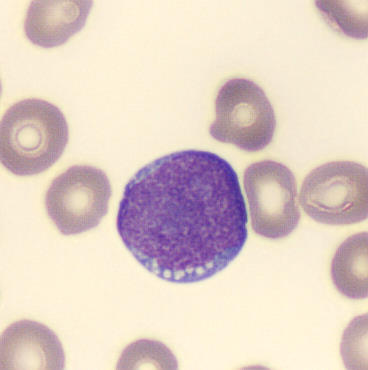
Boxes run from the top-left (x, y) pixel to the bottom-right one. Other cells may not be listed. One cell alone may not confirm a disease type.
Stained blood film.
Undifferentiated blast: (112, 145) to (250, 285)